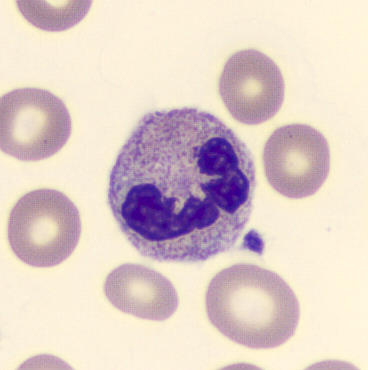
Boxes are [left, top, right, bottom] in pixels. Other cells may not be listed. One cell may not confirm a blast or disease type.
Peripheral blood smear.
Neutrophil: [105, 104, 258, 265]